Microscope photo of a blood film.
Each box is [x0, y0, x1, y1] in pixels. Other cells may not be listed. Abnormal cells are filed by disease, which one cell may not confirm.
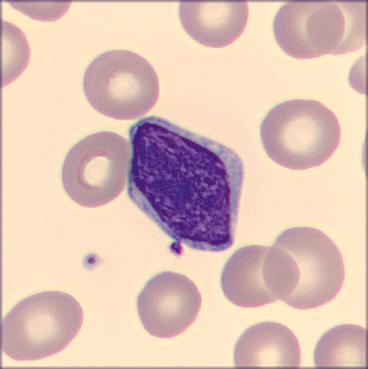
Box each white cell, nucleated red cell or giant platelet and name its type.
Chronic lymphocytic leukemia cell: [126, 113, 244, 252]